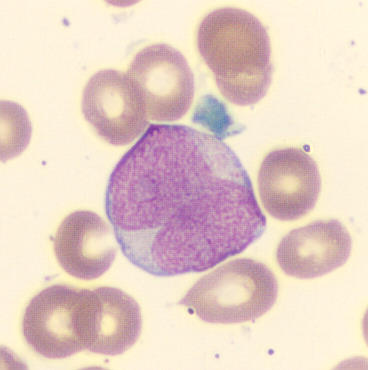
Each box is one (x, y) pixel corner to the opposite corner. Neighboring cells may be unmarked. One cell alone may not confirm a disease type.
Peripheral blood smear.
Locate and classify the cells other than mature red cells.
Acute promyelocytic leukemia (AML-M3) cell: (100, 123) to (266, 281)